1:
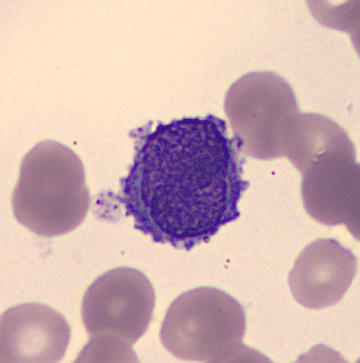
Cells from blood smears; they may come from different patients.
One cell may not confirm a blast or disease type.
Acute promyelocytic leukemia (AML-M3) cell.
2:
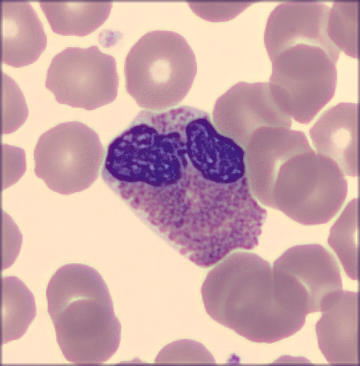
Eosinophil.
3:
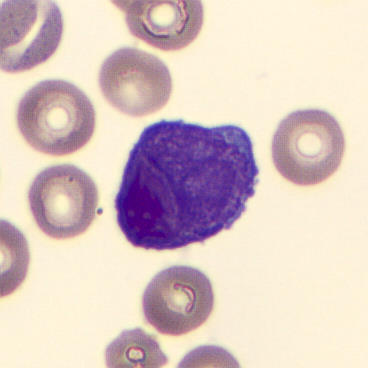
Acute promyelocytic leukemia (AML-M3) cell.